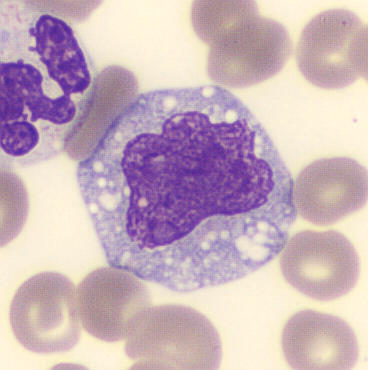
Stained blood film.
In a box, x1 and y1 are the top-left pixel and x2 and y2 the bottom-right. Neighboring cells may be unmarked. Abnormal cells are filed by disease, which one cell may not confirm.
x1=78 y1=81 x2=295 y2=296: monocyte